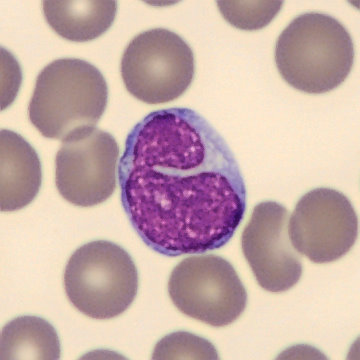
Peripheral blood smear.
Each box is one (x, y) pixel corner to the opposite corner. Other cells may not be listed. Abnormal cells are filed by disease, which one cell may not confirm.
(116, 104) to (251, 259): follicular lymphoma cell